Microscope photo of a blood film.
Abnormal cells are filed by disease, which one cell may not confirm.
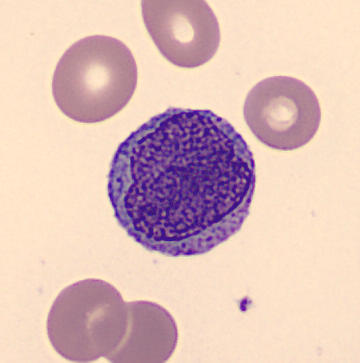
This is a monoblast.